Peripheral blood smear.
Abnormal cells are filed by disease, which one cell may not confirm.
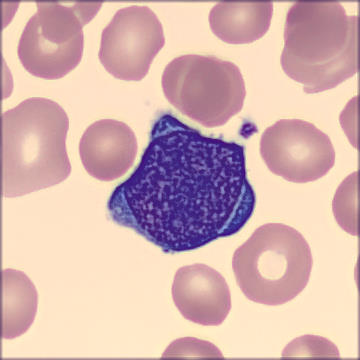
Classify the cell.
The cell is a lymphoblast.